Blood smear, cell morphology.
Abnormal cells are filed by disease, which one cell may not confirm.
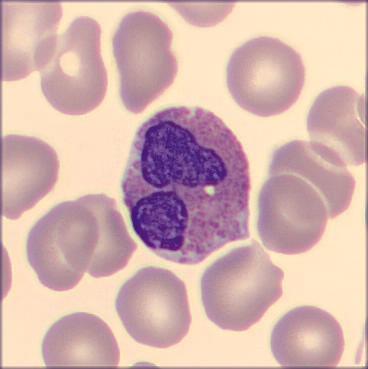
This is an eosinophil.